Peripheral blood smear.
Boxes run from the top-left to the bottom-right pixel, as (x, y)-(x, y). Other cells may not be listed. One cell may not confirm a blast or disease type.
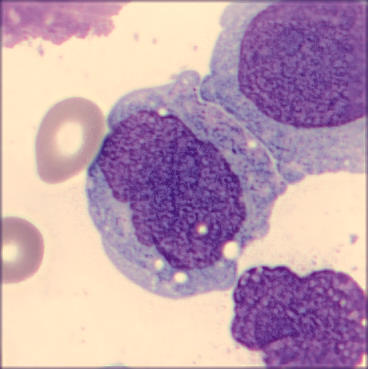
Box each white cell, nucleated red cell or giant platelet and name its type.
3 cells are marked: monoblast (2) and lysed cell (1).
Monoblast: (68, 74)-(304, 315)
Monoblast: (202, 5)-(368, 157)
Lysed cell: (236, 256)-(352, 362)